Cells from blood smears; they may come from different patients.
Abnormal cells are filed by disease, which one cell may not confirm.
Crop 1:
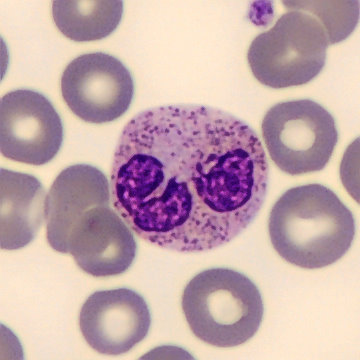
Neutrophil.
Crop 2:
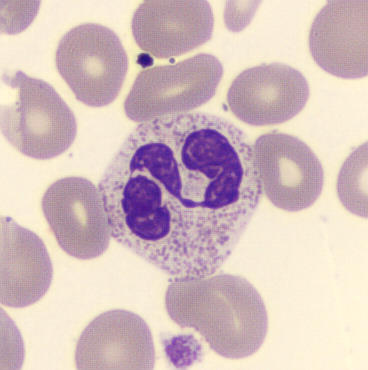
Neutrophil.
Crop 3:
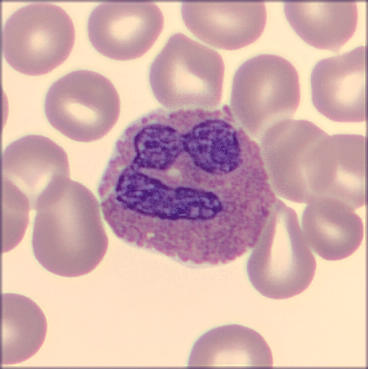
Eosinophil.
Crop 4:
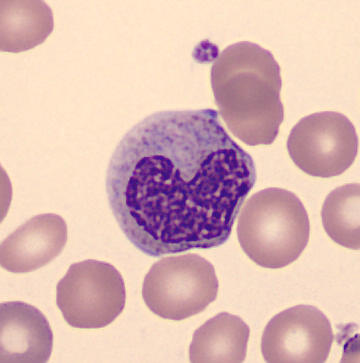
Metamyelocyte.
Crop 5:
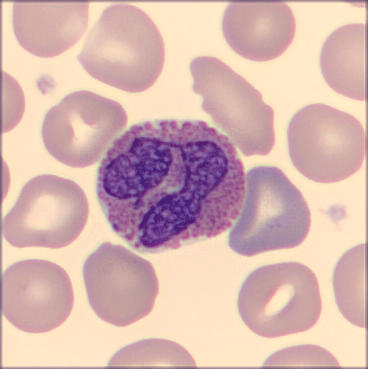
Eosinophil.
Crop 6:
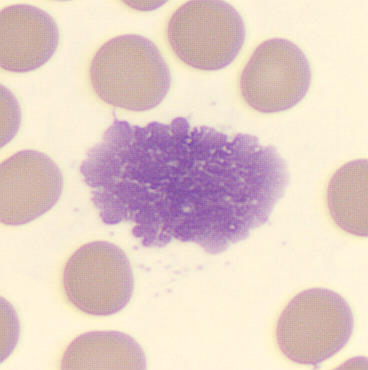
Lysed cell.